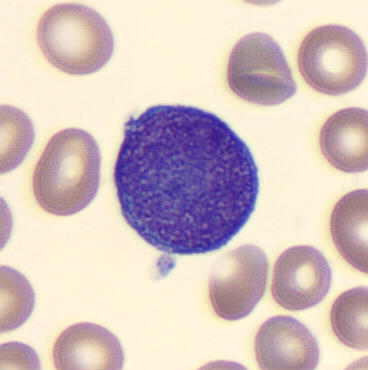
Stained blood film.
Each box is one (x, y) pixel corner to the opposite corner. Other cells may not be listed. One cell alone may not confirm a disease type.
Monoblast: (109, 100) to (263, 257)